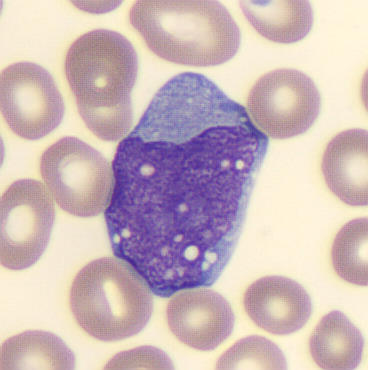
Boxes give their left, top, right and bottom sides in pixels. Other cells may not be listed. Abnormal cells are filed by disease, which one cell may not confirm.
Stained blood film.
left=96, top=65, right=274, bottom=299: undifferentiated blast